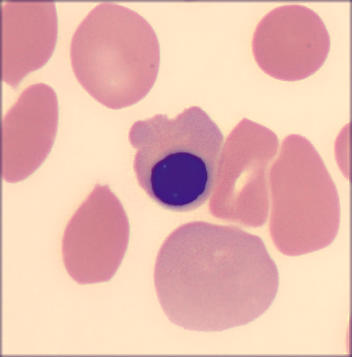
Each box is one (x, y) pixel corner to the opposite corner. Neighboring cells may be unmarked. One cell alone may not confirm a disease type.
Stained blood film.
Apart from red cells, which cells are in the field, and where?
Erythroblast: (130, 108) to (222, 210)